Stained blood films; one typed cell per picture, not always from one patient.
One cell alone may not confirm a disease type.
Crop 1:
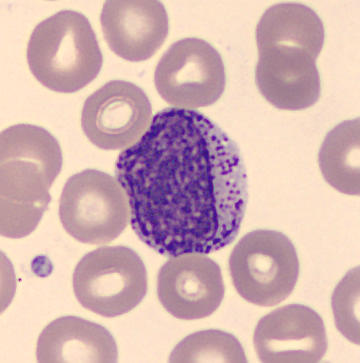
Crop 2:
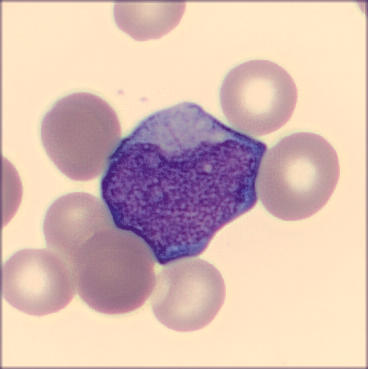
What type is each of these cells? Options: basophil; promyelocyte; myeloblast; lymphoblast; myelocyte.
Crop 1: myelocyte
Crop 2: myeloblast